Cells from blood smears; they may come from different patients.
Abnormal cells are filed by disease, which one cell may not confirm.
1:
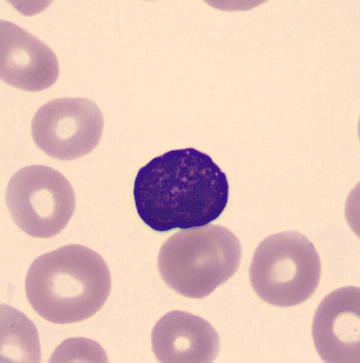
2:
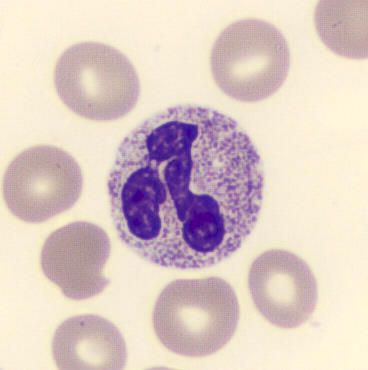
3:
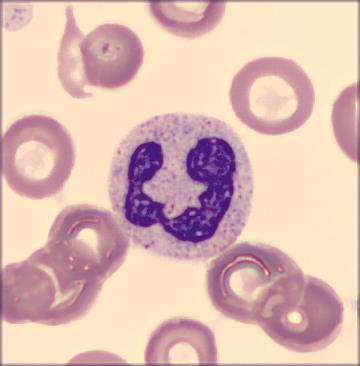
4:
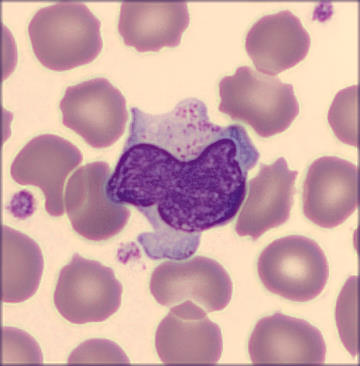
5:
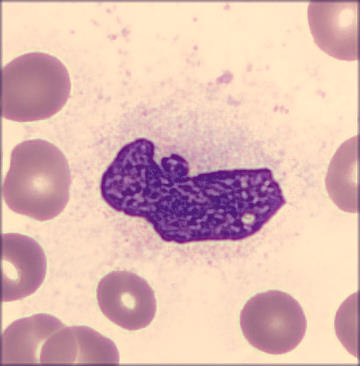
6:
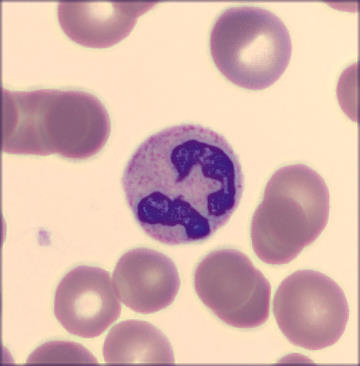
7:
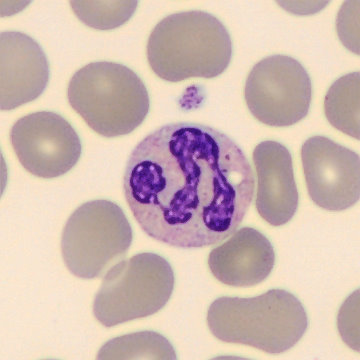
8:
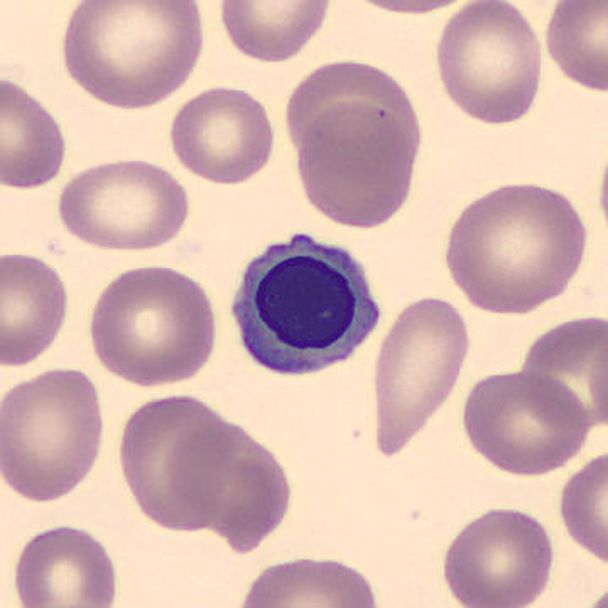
1: lymphocyte
2: neutrophil
3: neutrophil
4: large granular lymphocyte
5: lysed cell
6: neutrophil
7: neutrophil
8: erythroblast